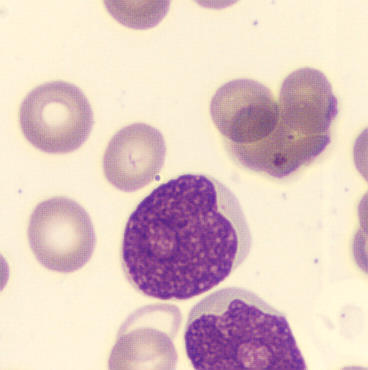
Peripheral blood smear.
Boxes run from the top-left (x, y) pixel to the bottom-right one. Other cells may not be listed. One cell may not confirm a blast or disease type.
Lymphoblast: (117, 171) to (251, 303)
Lymphoblast: (181, 283) to (309, 370)